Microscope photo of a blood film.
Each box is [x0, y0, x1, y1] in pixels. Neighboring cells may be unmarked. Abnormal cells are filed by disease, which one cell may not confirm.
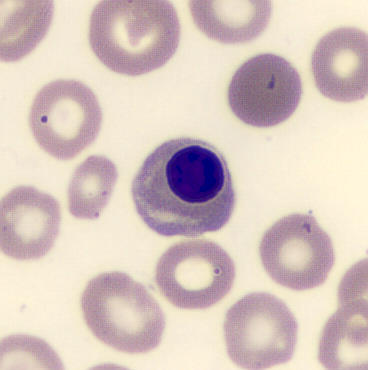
Erythroblast: [130, 134, 238, 239]